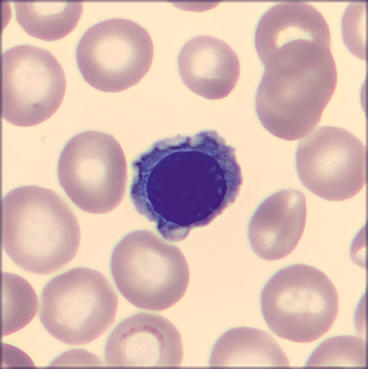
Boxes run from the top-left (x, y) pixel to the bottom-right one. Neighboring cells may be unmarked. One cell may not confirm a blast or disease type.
Microscope photo of a blood film.
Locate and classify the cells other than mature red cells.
Erythroblast: (129, 128) to (242, 240)